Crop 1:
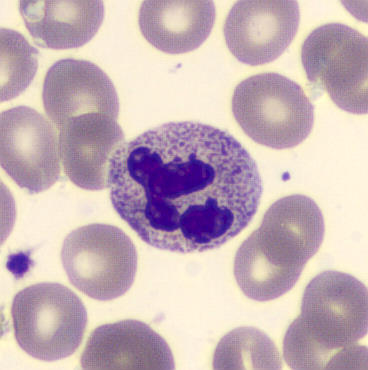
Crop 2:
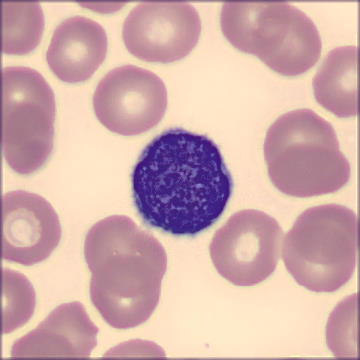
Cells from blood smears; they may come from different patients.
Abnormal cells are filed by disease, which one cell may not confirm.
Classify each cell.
Crop 1: neutrophil
Crop 2: lymphocyte